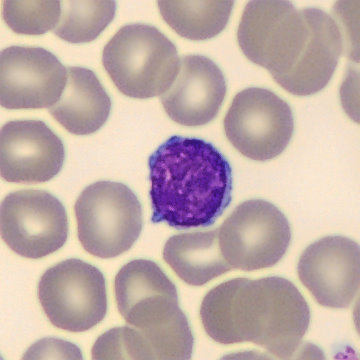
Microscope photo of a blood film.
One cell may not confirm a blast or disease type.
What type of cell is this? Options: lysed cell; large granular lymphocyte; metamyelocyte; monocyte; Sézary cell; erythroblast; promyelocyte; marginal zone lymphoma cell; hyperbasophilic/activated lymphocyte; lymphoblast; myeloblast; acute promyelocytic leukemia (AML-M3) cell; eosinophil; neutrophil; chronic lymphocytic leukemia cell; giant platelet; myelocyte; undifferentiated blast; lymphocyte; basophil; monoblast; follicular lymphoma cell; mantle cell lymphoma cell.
Lymphocyte.